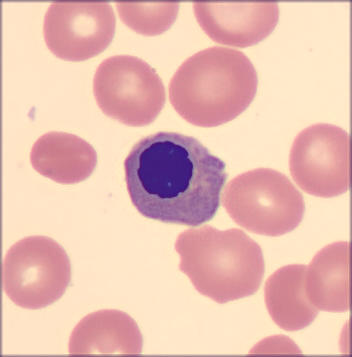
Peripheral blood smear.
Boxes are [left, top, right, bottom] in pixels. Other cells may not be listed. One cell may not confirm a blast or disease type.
Erythroblast: [123, 129, 226, 225]